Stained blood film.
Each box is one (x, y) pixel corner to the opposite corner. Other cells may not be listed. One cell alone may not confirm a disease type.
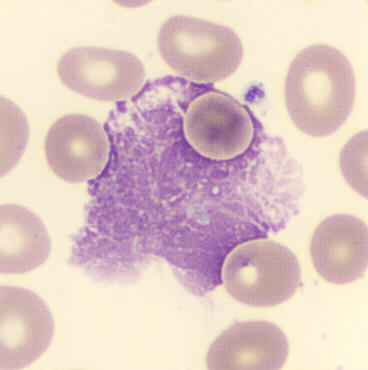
Lysed cell: (73, 70) to (301, 298)